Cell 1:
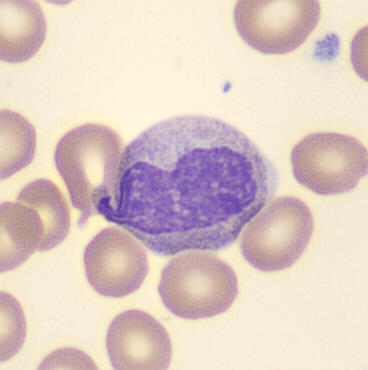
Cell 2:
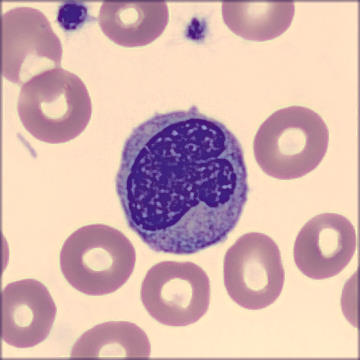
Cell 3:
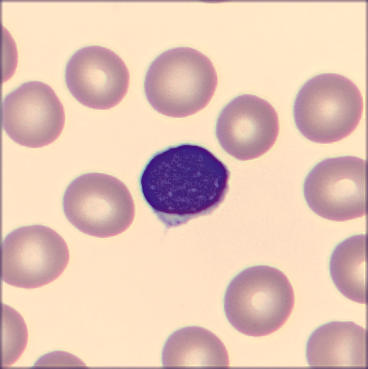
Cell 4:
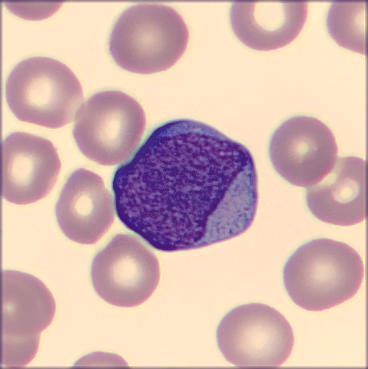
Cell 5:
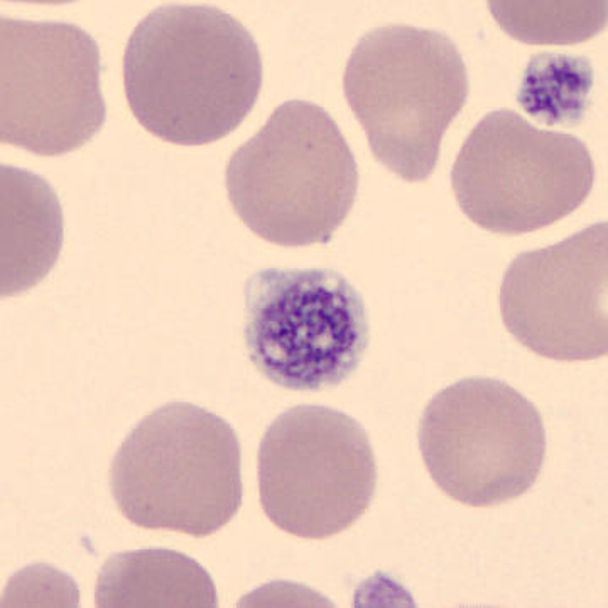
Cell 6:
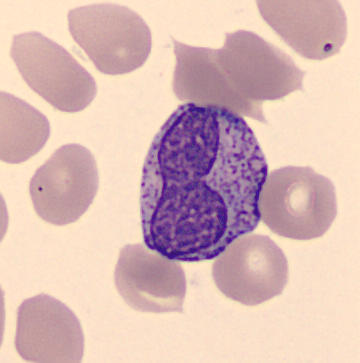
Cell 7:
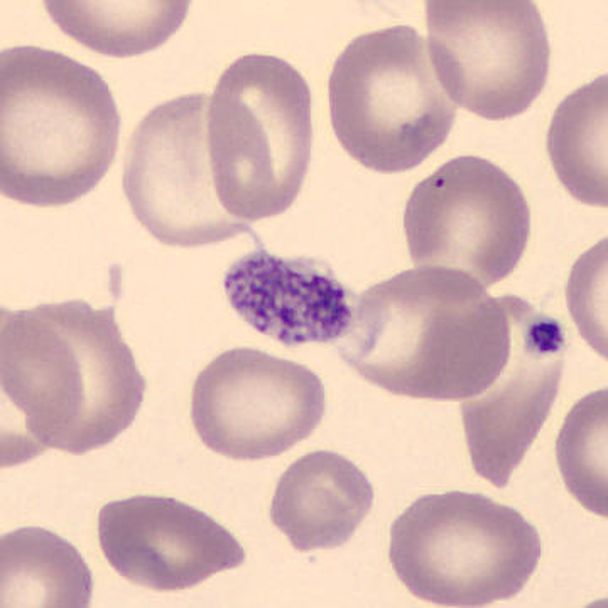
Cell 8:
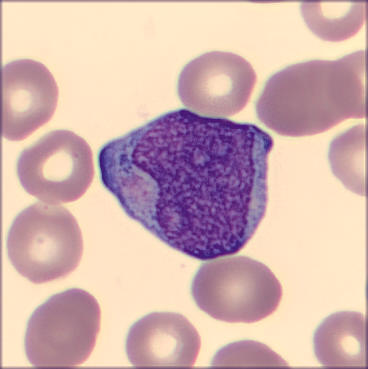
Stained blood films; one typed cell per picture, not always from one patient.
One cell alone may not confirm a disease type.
Cell 1: metamyelocyte
Cell 2: monocyte
Cell 3: lymphocyte
Cell 4: myeloblast
Cell 5: giant platelet
Cell 6: metamyelocyte
Cell 7: giant platelet
Cell 8: myeloblast